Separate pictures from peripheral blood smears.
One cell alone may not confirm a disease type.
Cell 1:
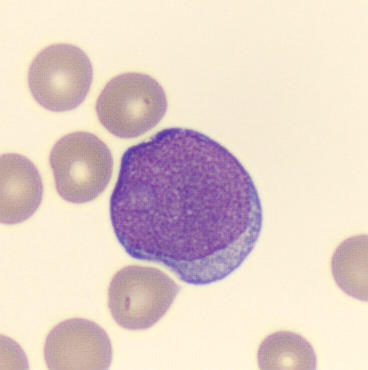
Undifferentiated blast.
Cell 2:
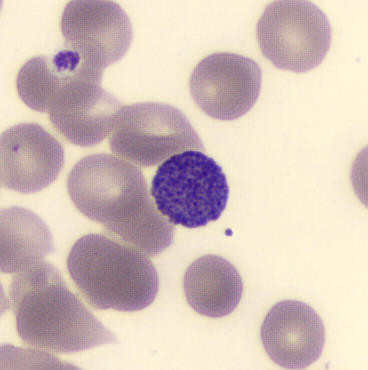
Giant platelet.